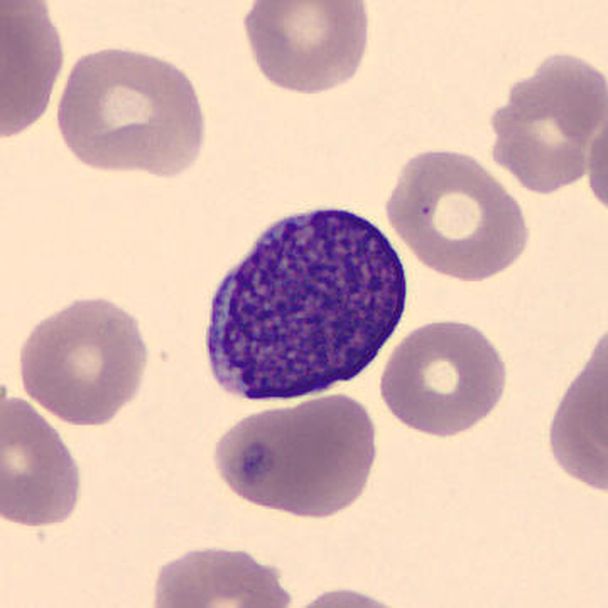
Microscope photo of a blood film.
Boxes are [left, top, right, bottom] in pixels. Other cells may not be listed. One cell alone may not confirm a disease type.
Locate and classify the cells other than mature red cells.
Undifferentiated blast: [207, 204, 408, 402]